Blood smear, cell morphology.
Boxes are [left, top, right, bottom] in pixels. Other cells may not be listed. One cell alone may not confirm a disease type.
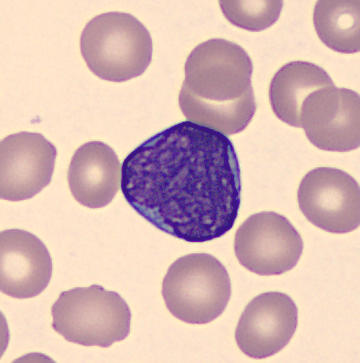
[118, 119, 244, 244]: lymphoblast